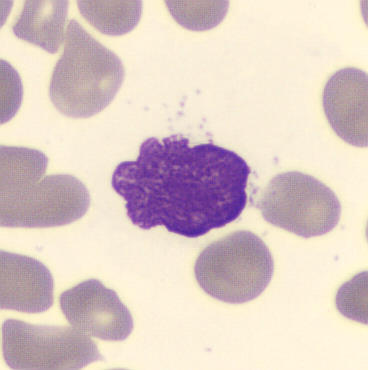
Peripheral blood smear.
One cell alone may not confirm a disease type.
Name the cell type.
This is a lysed cell.